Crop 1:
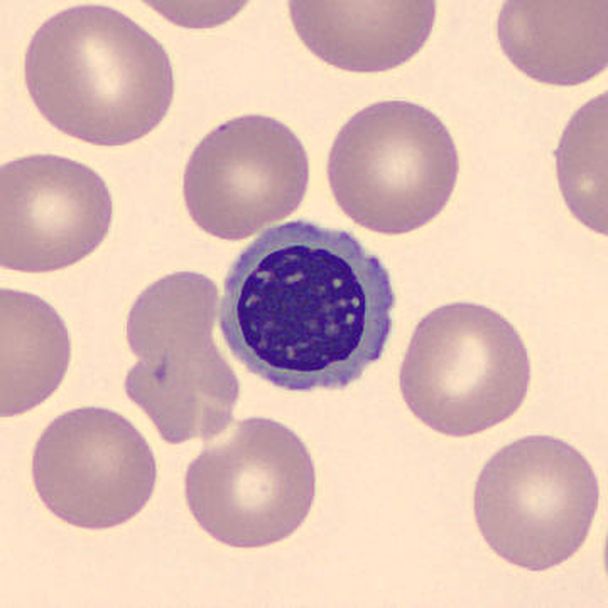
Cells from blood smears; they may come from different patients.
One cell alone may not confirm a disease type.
Erythroblast.
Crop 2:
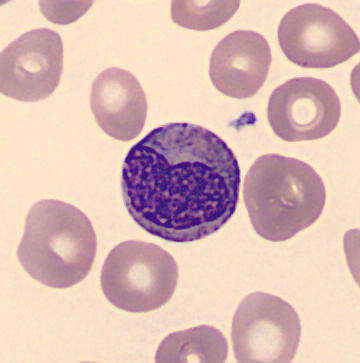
Metamyelocyte.
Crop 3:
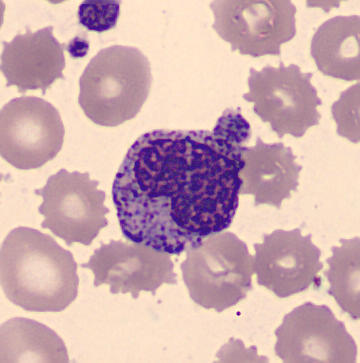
Metamyelocyte.